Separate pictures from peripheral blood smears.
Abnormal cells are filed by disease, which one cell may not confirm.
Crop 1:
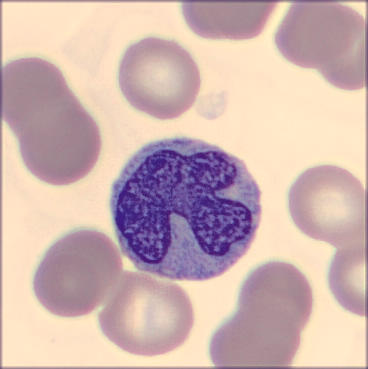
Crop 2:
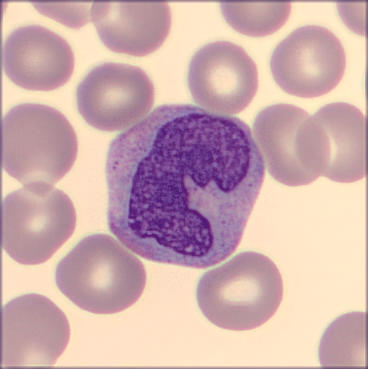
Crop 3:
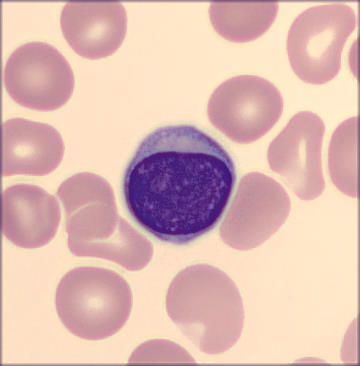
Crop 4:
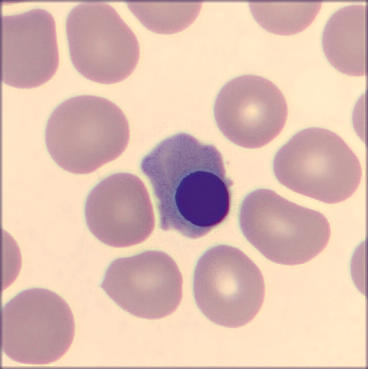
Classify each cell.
Crop 1: monocyte
Crop 2: monocyte
Crop 3: lymphocyte
Crop 4: erythroblast